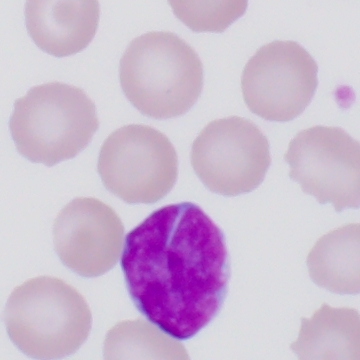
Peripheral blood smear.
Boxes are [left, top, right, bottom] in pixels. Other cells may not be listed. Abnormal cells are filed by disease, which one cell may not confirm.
Follicular lymphoma cell: [120, 200, 234, 339]